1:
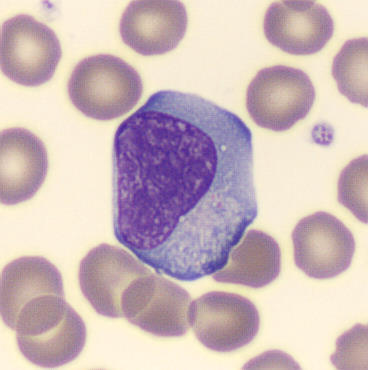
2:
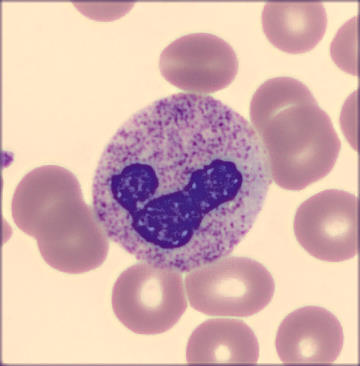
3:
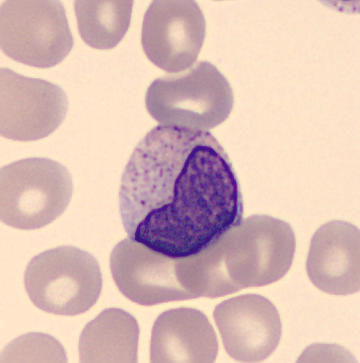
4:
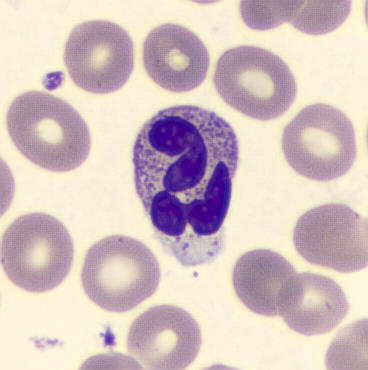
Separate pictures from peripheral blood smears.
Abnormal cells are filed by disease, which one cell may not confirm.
1: hyperbasophilic/activated lymphocyte
2: neutrophil
3: metamyelocyte
4: neutrophil